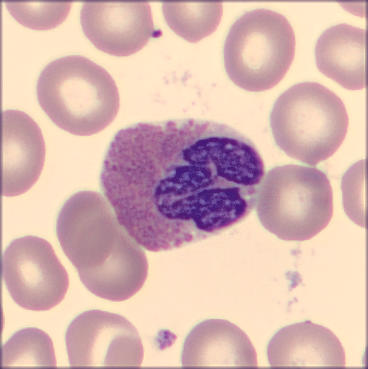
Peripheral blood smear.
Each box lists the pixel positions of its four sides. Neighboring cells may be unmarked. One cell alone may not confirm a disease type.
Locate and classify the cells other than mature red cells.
Eosinophil: left=99, top=115, right=265, bottom=253